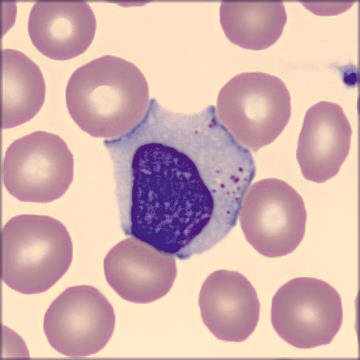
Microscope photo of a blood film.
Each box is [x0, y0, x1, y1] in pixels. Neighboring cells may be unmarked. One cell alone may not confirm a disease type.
[107, 102, 254, 260]: large granular lymphocyte